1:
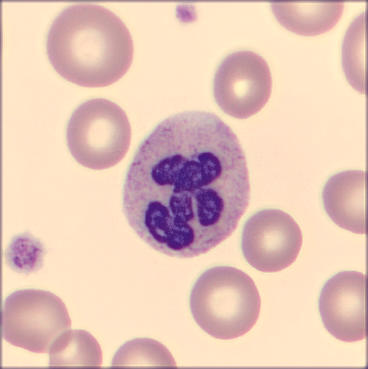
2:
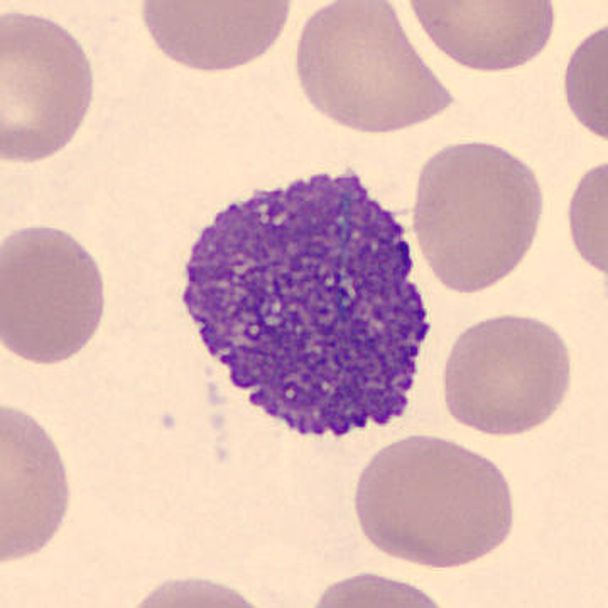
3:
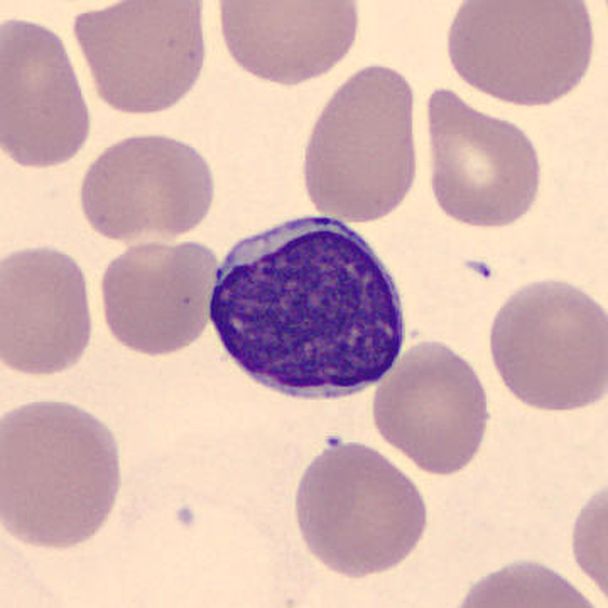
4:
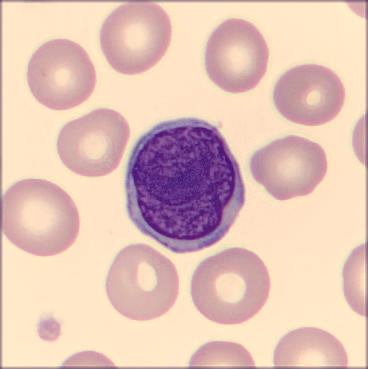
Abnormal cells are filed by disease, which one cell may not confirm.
Separate pictures from peripheral blood smears.
1: neutrophil
2: lysed cell
3: lymphocyte
4: Sézary cell